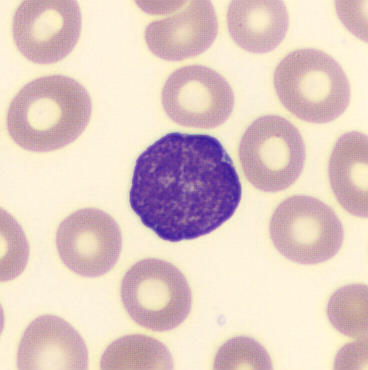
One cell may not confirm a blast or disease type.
Microscope photo of a blood film.
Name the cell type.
Mantle cell lymphoma cell.